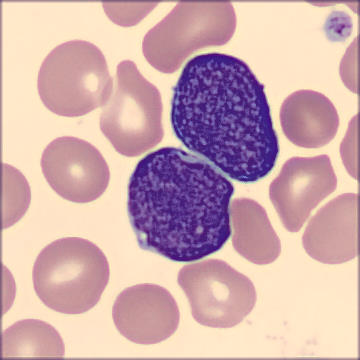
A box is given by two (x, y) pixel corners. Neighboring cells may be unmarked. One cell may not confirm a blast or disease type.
Stained blood film.
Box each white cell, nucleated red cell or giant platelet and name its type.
Undifferentiated blast: (125, 145)-(234, 263)
Undifferentiated blast: (168, 51)-(277, 180)